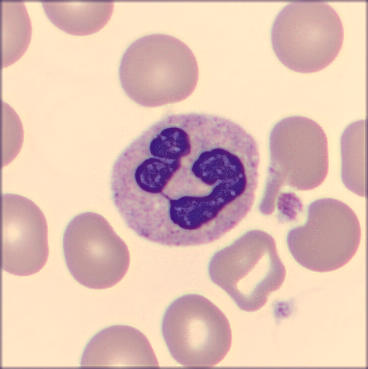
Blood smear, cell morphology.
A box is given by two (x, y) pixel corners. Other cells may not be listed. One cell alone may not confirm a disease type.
Neutrophil: (108, 108)-(261, 248)